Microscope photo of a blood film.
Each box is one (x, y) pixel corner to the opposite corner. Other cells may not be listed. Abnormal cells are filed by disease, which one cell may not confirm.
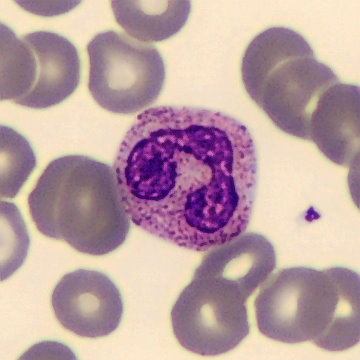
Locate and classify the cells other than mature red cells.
Neutrophil: (112, 101) to (261, 252)